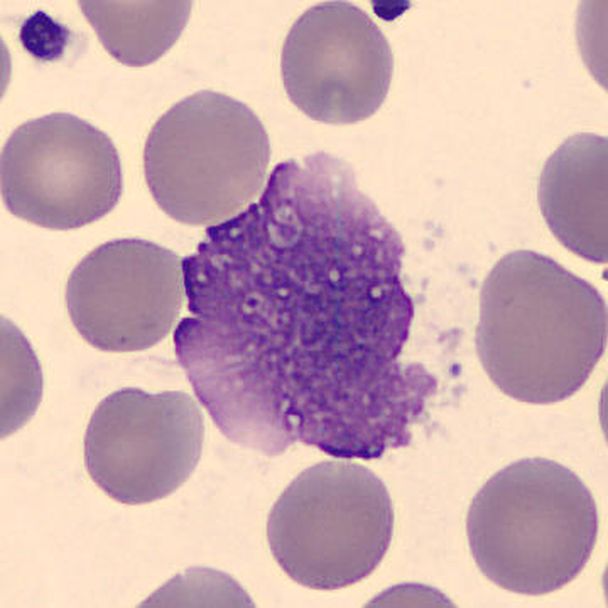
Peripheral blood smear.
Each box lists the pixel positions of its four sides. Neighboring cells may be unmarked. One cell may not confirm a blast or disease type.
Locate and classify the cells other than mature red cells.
Lysed cell: left=169, top=154, right=434, bottom=462